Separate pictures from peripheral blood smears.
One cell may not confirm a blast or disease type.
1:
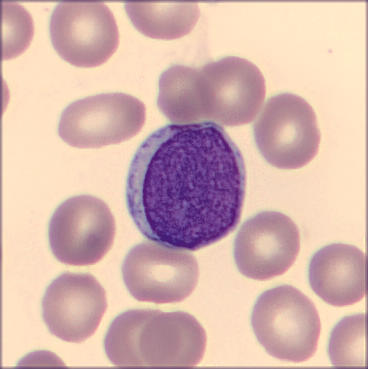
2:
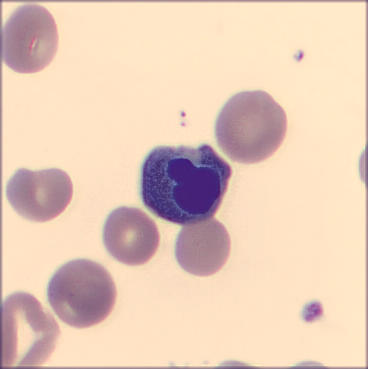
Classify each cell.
1: myeloblast
2: erythroblast